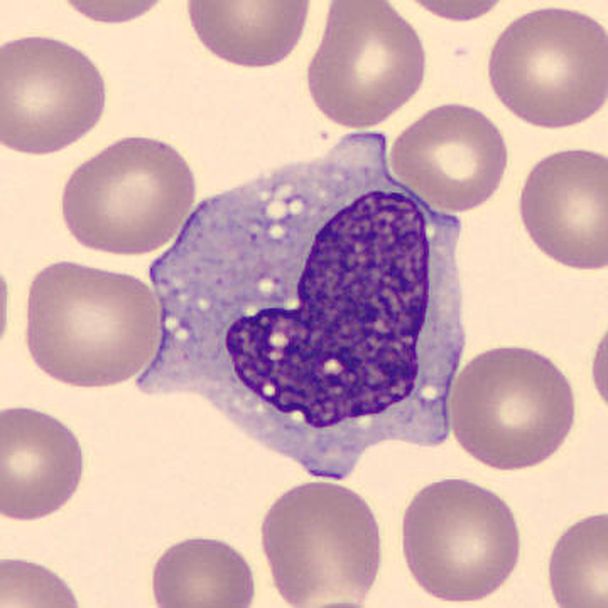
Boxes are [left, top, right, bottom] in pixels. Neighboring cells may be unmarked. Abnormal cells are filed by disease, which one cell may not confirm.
Microscope photo of a blood film.
Monocyte: [141, 137, 464, 484]